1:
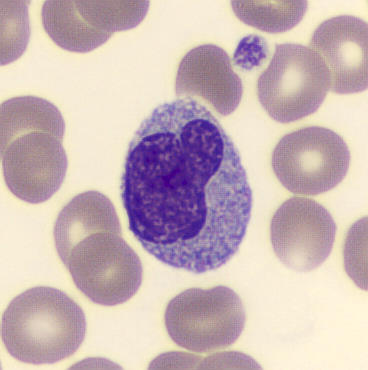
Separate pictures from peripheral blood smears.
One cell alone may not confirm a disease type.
Monocyte.
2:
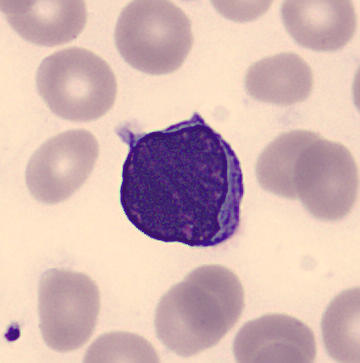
Sézary cell.